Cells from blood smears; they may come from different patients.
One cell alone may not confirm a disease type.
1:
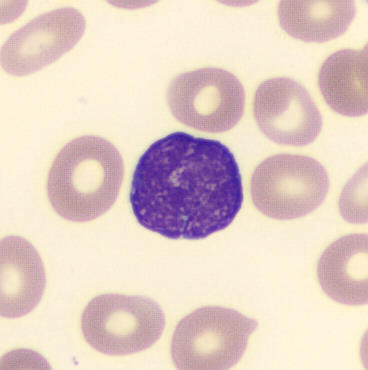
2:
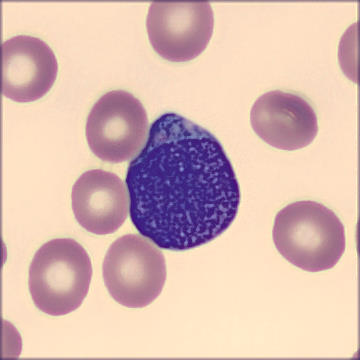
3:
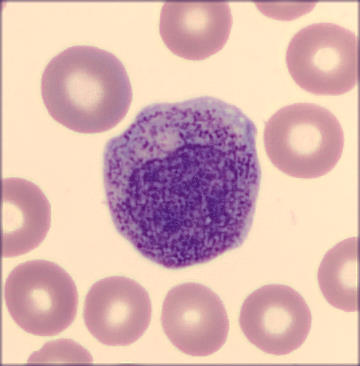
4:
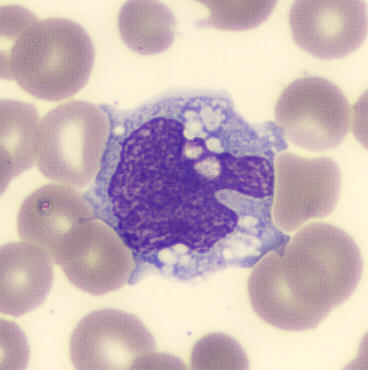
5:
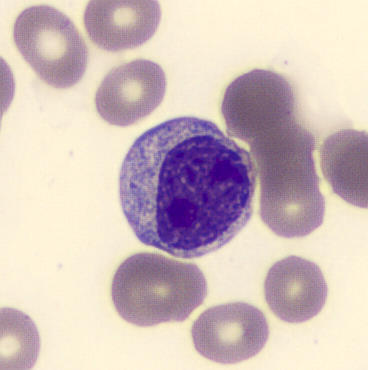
1: mantle cell lymphoma cell
2: myeloblast
3: myelocyte
4: monocyte
5: myelocyte